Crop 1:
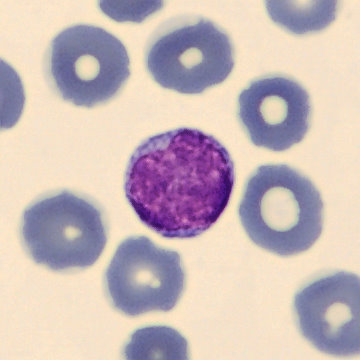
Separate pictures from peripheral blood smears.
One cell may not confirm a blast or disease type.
Chronic lymphocytic leukemia cell.
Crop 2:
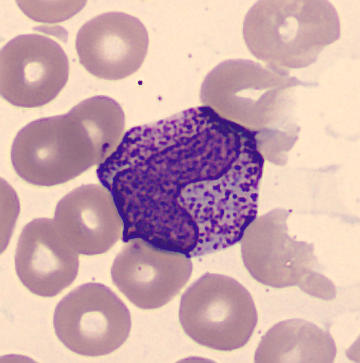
Metamyelocyte.